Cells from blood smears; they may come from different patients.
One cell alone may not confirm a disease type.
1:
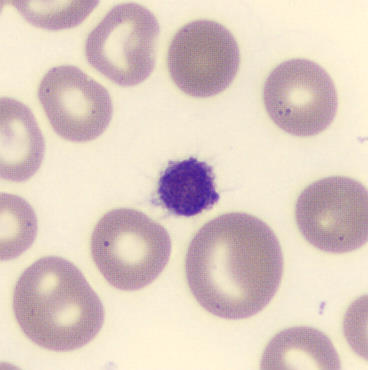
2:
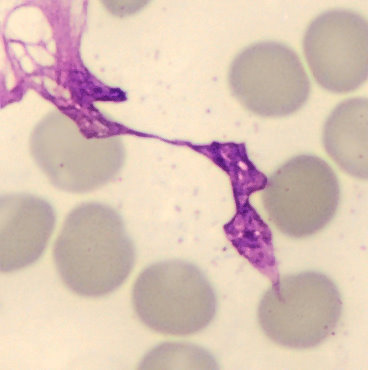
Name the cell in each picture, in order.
1: giant platelet
2: lysed cell